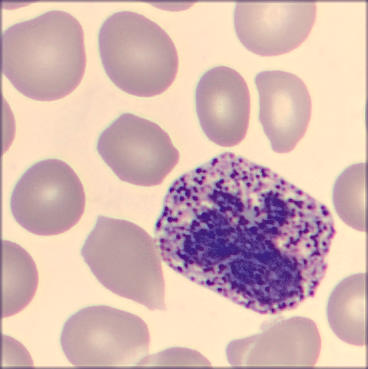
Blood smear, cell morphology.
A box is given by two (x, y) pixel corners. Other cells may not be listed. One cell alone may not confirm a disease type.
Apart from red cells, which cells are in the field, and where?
Basophil: (152, 151)-(336, 317)